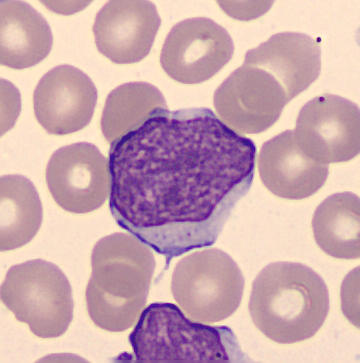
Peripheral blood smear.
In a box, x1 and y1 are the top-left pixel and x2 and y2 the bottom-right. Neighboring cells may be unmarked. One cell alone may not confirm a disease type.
Mantle cell lymphoma cell: x1=106 y1=104 x2=257 y2=256